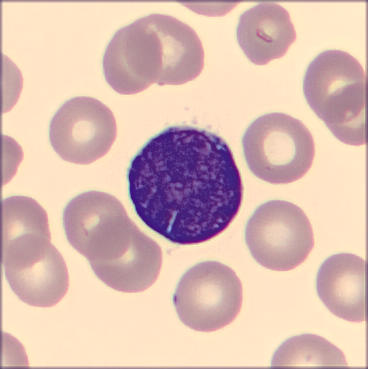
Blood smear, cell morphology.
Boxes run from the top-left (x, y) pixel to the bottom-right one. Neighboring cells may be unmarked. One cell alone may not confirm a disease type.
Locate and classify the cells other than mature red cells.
Lymphoblast: (127, 124) to (243, 248)